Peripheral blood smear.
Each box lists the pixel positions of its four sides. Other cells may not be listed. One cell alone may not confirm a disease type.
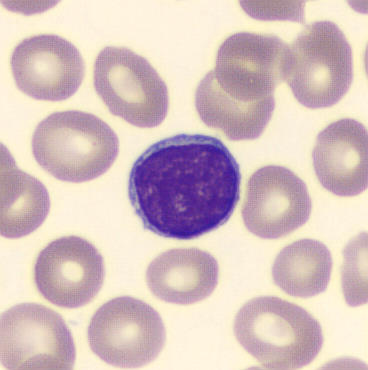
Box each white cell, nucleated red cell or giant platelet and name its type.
Marginal zone lymphoma cell: left=126, top=131, right=243, bottom=241